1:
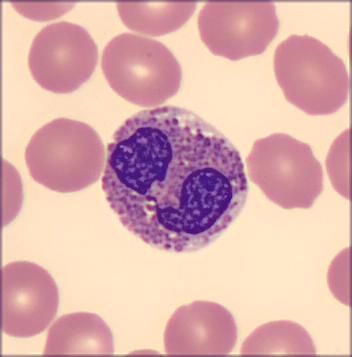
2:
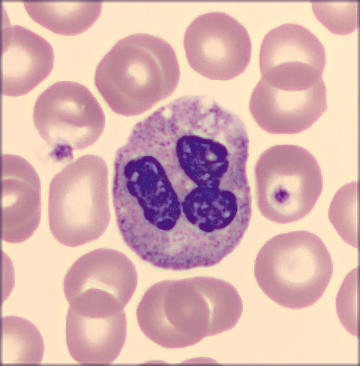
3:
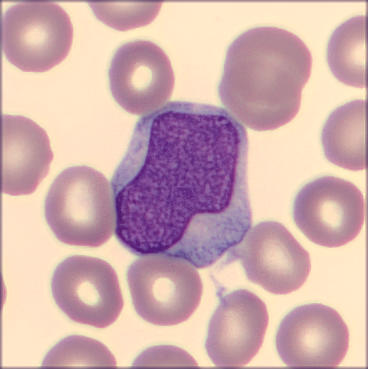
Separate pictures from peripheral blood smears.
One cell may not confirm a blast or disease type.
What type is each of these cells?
1: eosinophil
2: neutrophil
3: monoblast